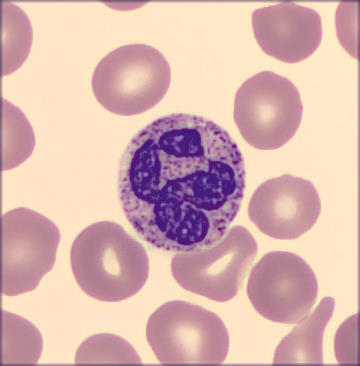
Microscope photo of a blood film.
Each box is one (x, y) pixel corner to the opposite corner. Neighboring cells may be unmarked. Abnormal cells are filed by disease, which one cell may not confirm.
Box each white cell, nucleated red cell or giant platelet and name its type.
Neutrophil: (116, 110) to (248, 254)